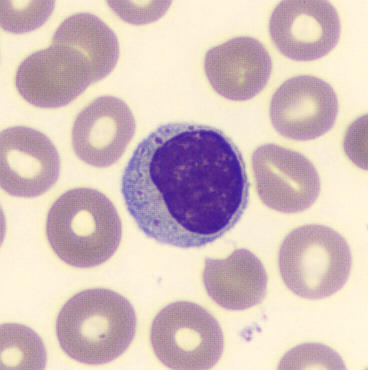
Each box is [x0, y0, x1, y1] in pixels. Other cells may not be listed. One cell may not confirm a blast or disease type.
Stained blood film.
[120, 118, 251, 250]: large granular lymphocyte